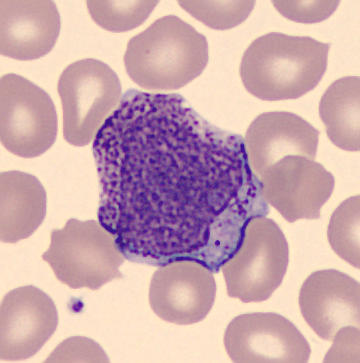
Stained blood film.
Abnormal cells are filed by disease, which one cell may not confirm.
The cell is a promyelocyte.